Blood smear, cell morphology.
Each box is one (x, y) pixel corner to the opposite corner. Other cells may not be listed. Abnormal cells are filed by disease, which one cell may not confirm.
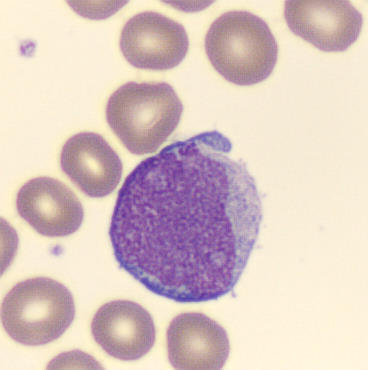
(106, 128) to (266, 305): undifferentiated blast